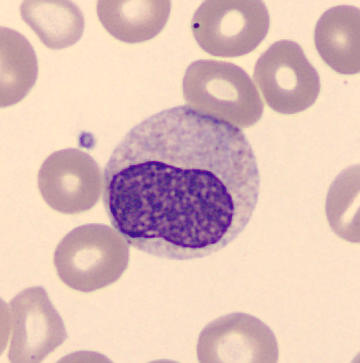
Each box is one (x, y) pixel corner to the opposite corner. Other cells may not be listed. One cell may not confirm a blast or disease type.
Microscope photo of a blood film.
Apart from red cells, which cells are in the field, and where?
Metamyelocyte: (102, 105) to (261, 263)